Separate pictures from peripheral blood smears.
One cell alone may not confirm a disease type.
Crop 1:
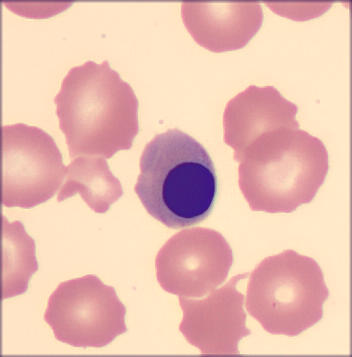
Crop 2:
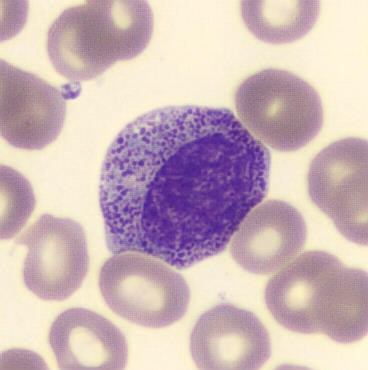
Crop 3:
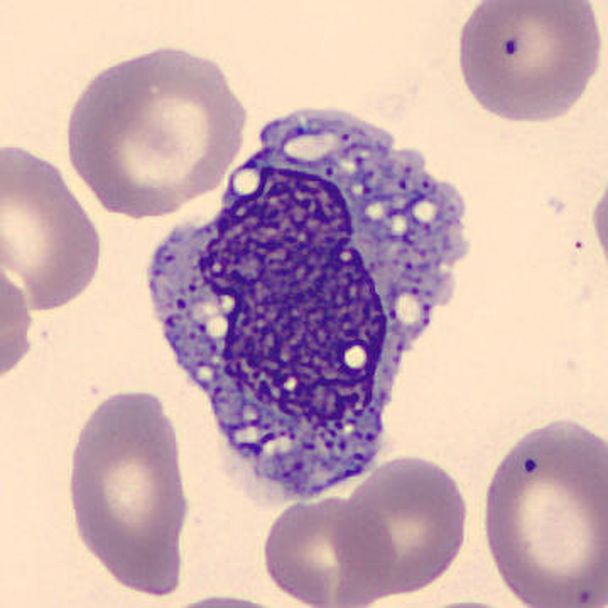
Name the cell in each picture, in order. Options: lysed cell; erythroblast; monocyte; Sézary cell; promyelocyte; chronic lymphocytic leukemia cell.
Crop 1: erythroblast
Crop 2: promyelocyte
Crop 3: monocyte